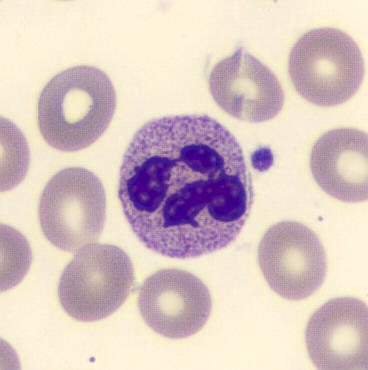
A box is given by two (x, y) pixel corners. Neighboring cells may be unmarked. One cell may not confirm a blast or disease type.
Stained blood film.
(114, 112)-(257, 262): neutrophil